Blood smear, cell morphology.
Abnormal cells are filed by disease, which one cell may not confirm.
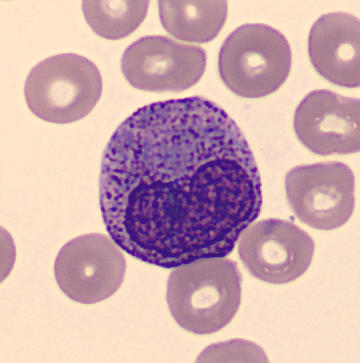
Myelocyte.